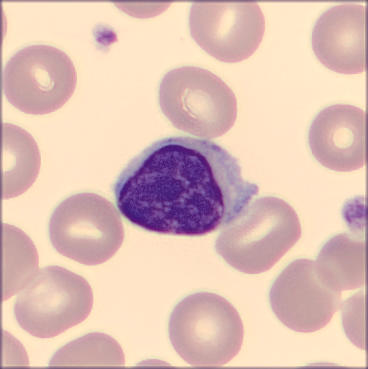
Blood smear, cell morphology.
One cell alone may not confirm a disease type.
Chronic lymphocytic leukemia cell.